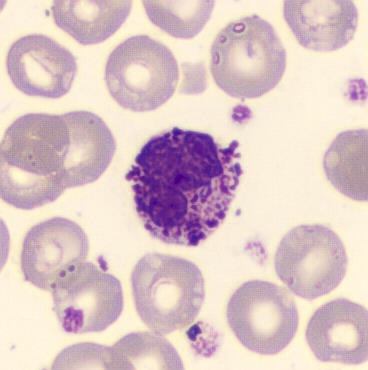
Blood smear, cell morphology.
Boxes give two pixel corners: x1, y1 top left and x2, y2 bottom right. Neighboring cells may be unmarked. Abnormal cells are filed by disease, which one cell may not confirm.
x1=125 y1=125 x2=244 y2=249: basophil